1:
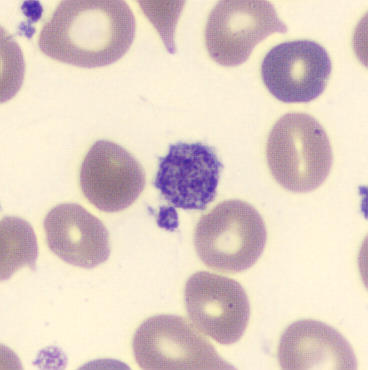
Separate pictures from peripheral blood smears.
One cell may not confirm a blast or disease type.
Giant platelet.
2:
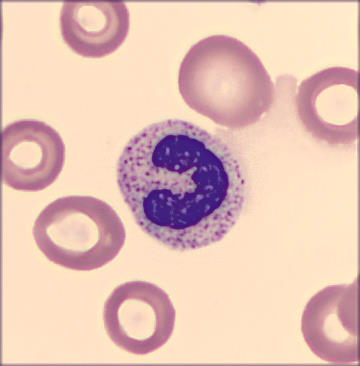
Neutrophil.
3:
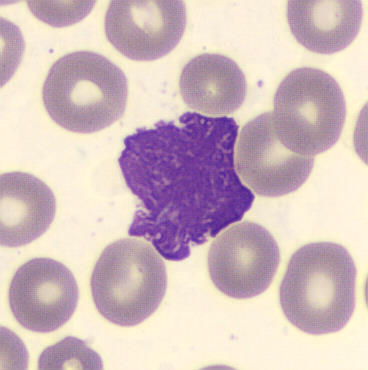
Lysed cell.
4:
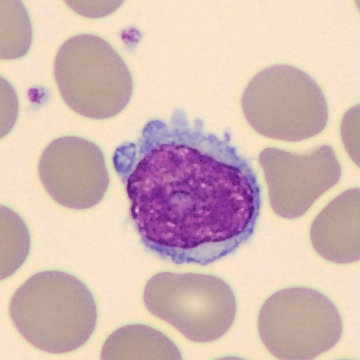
Chronic lymphocytic leukemia cell.